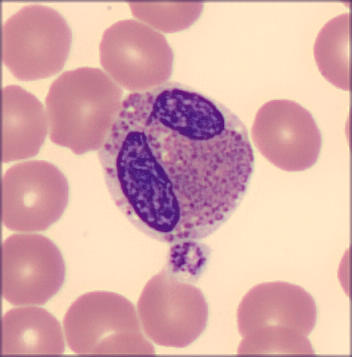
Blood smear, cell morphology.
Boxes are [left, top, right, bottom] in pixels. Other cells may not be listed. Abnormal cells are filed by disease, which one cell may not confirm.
Eosinophil: [97, 84, 255, 242]